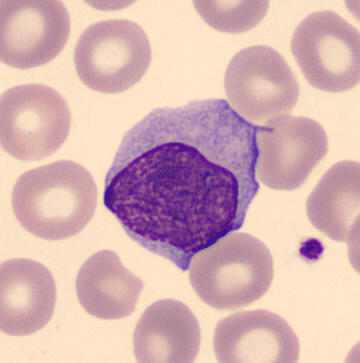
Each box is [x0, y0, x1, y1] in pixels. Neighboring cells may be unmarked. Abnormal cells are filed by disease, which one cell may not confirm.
Microscope photo of a blood film.
[103, 99, 262, 270]: hyperbasophilic/activated lymphocyte